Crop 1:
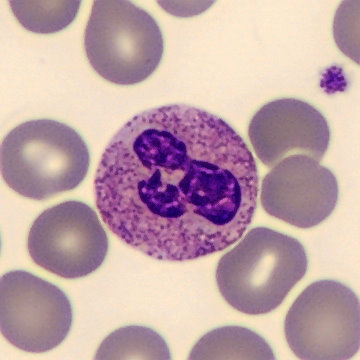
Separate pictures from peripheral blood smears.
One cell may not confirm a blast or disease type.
Neutrophil.
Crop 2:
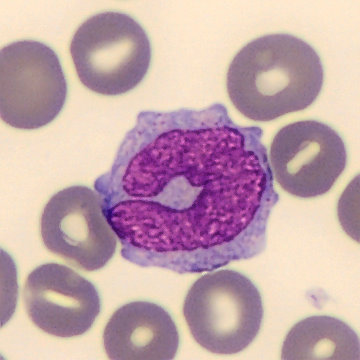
Monocyte.
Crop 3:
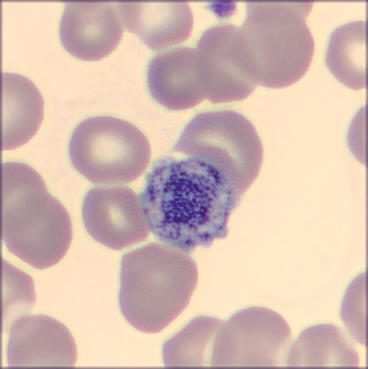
Giant platelet.